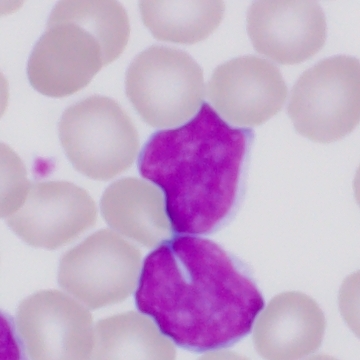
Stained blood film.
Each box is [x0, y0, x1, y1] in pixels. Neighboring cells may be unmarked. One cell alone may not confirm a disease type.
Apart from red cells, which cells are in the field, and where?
Follicular lymphoma cell: [133, 234, 265, 352]
Follicular lymphoma cell: [138, 101, 255, 235]